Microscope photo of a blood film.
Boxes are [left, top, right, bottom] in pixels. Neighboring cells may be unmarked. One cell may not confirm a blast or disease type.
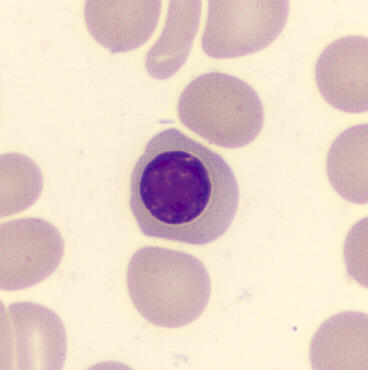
Erythroblast: [128, 127, 240, 248]